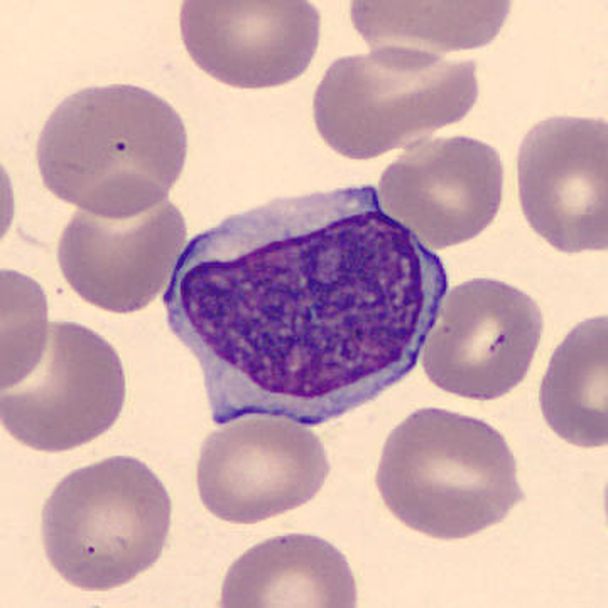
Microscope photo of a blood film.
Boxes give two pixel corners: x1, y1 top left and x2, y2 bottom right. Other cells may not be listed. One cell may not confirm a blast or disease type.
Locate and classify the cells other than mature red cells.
Marginal zone lymphoma cell: x1=165 y1=186 x2=448 y2=429